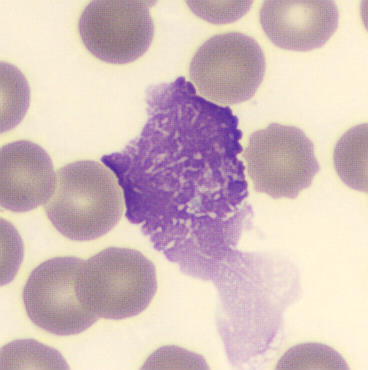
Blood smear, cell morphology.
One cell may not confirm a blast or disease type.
Lysed cell.